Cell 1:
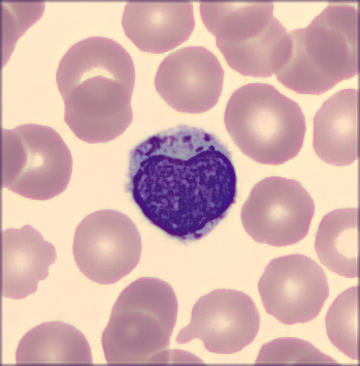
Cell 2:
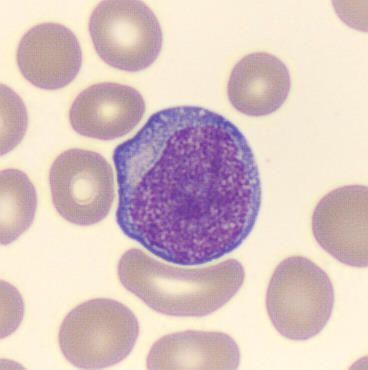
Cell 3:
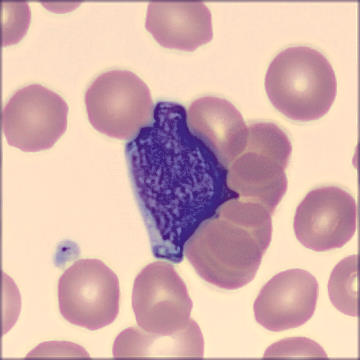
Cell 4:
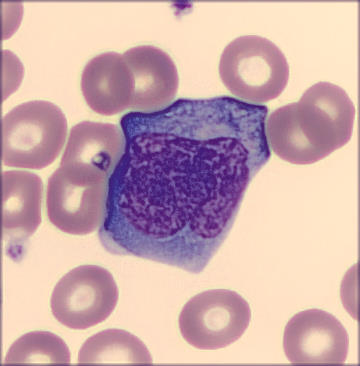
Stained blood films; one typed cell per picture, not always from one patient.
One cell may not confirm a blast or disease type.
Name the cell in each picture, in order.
Cell 1: large granular lymphocyte
Cell 2: undifferentiated blast
Cell 3: lymphoblast
Cell 4: large granular lymphocyte